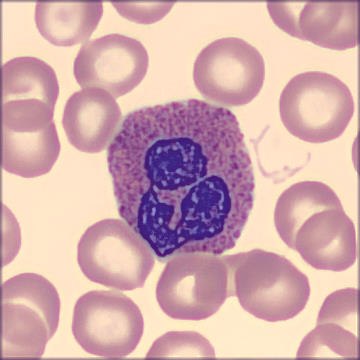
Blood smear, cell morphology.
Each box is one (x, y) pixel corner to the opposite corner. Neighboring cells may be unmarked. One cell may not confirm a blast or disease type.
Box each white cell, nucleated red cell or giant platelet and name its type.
Eosinophil: (106, 95) to (256, 259)